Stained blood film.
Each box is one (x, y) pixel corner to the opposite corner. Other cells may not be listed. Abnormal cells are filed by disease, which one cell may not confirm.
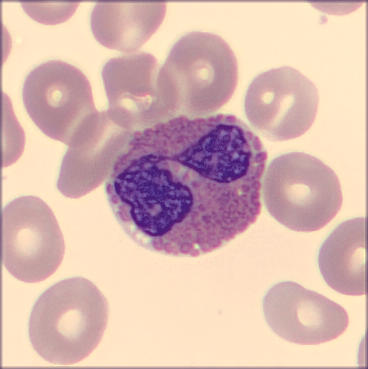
(105, 113) to (268, 260): eosinophil